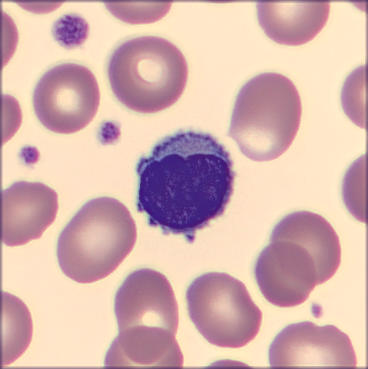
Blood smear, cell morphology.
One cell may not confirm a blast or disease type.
Lymphocyte.